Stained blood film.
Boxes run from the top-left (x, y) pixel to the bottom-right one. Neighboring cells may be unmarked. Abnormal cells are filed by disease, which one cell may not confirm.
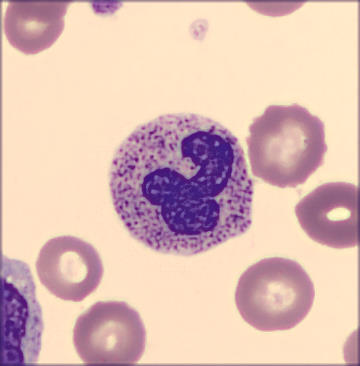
Neutrophil: (107, 110) to (254, 259)